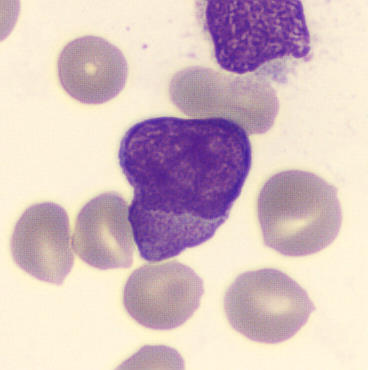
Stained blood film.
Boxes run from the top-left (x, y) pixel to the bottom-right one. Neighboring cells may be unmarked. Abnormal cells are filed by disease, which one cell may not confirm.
(116, 114) to (256, 265): acute promyelocytic leukemia (AML-M3) cell